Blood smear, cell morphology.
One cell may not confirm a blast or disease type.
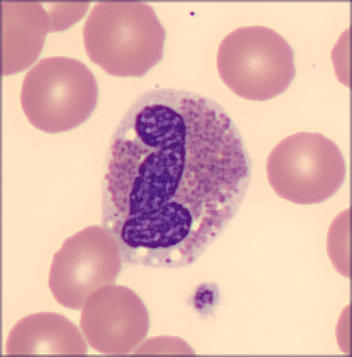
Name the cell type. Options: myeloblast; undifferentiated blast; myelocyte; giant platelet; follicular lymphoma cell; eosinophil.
The cell is an eosinophil.